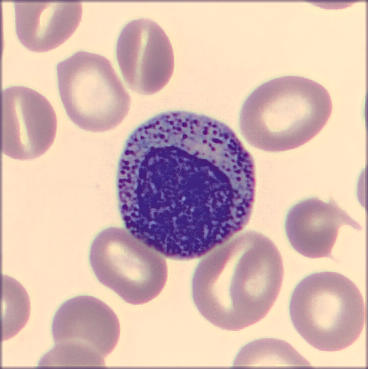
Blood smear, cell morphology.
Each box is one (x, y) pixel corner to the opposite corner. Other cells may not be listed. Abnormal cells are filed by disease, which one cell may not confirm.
Myelocyte: (114, 107) to (256, 260)